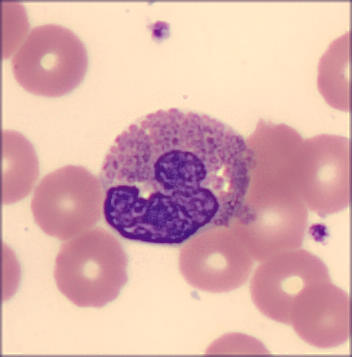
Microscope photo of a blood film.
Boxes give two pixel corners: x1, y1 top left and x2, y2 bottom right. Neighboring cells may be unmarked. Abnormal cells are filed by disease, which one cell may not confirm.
x1=99 y1=104 x2=251 y2=248: eosinophil